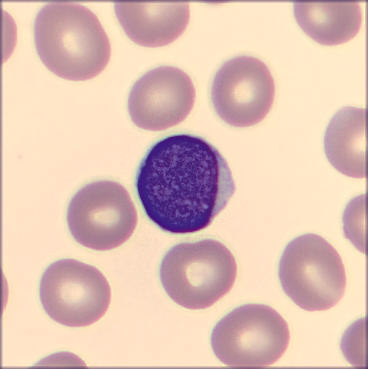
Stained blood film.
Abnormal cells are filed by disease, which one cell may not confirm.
Lymphocyte.